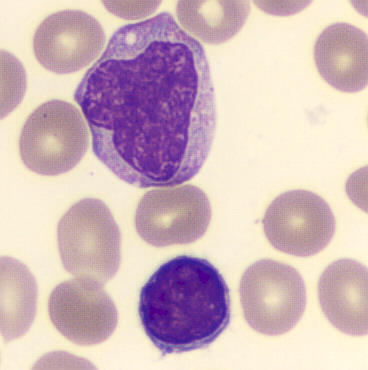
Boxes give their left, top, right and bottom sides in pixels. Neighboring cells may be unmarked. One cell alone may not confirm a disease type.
Peripheral blood smear.
left=72, top=12, right=221, bottom=190: monocyte
left=135, top=250, right=234, bottom=356: lymphocyte